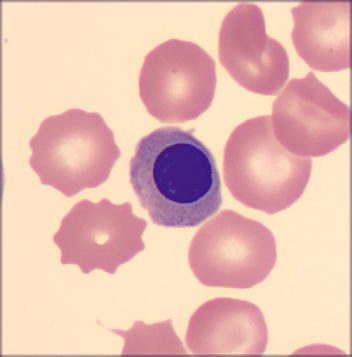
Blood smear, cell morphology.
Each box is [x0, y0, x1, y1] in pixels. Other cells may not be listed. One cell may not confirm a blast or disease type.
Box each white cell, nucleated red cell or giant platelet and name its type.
Erythroblast: [128, 125, 221, 229]